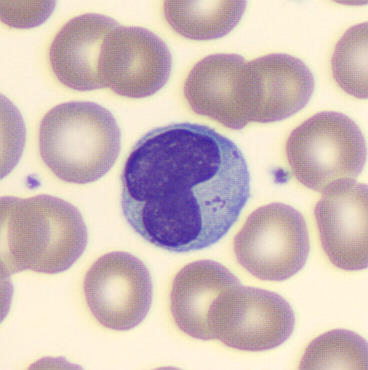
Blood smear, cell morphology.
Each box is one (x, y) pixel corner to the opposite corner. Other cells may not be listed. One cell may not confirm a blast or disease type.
Large granular lymphocyte: (117, 119) to (254, 256)